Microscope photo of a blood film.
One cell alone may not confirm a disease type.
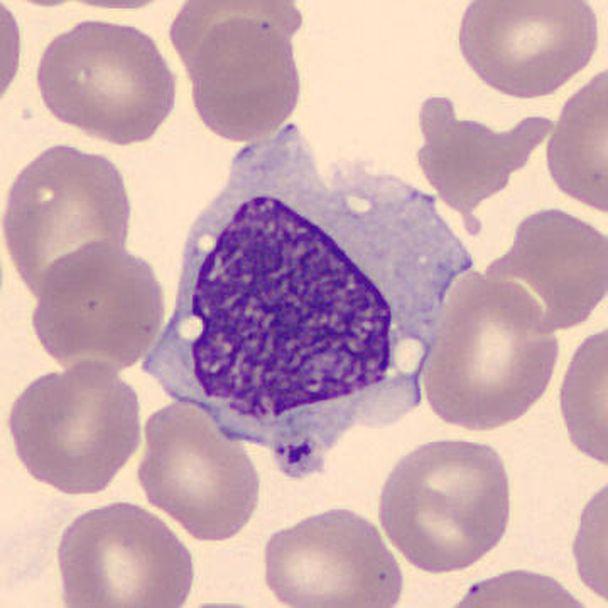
This is a hyperbasophilic/activated lymphocyte.